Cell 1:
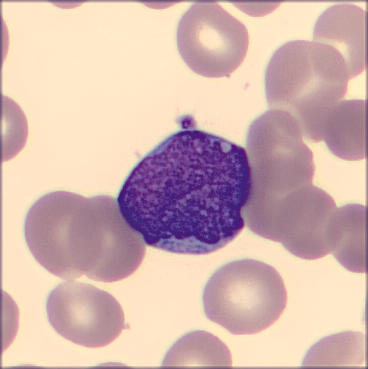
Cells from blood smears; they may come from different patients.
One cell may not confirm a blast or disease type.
Myeloblast.
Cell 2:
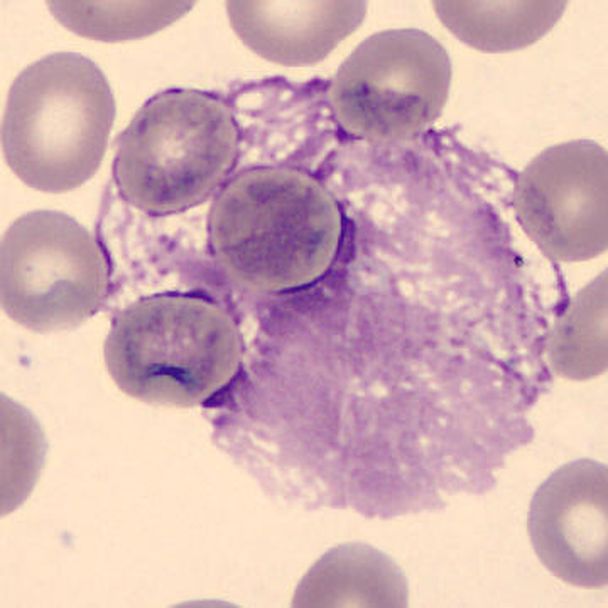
Lysed cell.
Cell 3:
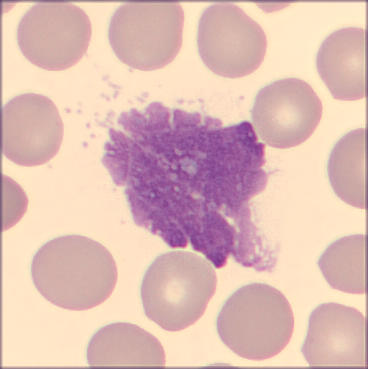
Lysed cell.
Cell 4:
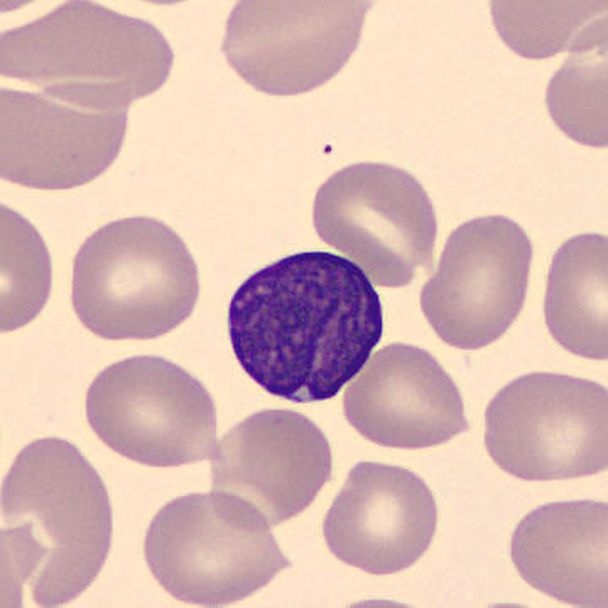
Follicular lymphoma cell.
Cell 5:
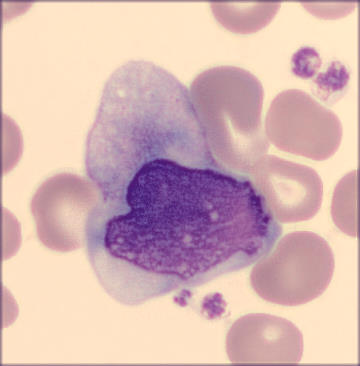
Monocyte.
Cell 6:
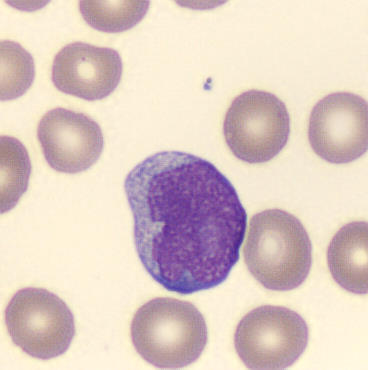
Undifferentiated blast.